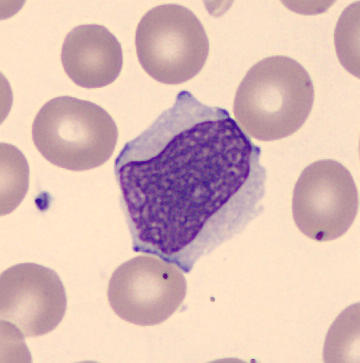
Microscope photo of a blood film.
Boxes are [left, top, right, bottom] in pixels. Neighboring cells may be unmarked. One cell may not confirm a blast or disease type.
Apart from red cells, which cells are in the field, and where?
Monocyte: [112, 92, 266, 273]